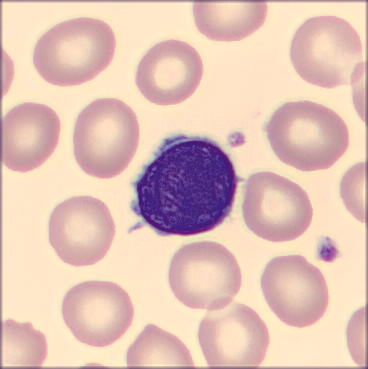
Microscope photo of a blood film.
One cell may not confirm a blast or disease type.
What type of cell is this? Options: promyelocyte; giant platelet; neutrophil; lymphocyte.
The cell is a lymphocyte.